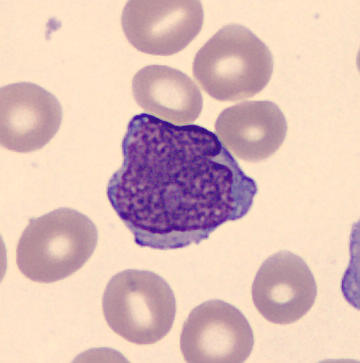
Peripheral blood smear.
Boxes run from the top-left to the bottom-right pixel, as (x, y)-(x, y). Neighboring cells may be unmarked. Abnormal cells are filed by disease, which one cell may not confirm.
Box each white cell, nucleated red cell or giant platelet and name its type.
Lymphoblast: (102, 111)-(254, 253)